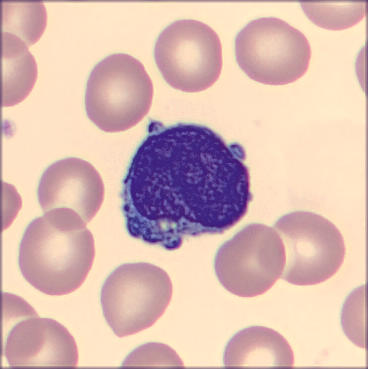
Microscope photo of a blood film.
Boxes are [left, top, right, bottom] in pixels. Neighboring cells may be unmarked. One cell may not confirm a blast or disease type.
[119, 119, 252, 248]: Sézary cell